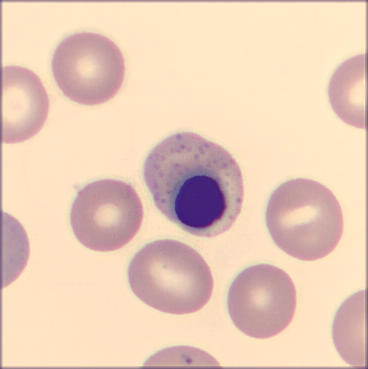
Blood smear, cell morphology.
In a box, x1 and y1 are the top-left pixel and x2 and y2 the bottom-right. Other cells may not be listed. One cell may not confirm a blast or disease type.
x1=143 y1=131 x2=243 y2=238: erythroblast